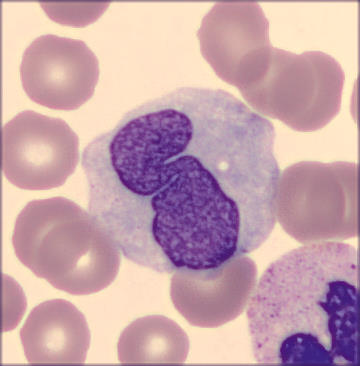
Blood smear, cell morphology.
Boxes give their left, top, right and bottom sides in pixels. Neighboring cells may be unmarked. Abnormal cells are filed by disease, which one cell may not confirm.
Monocyte: left=81, top=85, right=282, bottom=277
Neutrophil: left=244, top=241, right=358, bottom=366